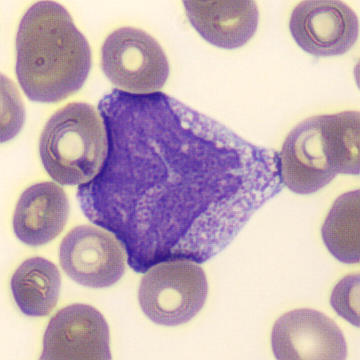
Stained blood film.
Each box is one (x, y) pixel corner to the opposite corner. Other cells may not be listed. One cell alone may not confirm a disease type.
Acute promyelocytic leukemia (AML-M3) cell: (71, 79) to (284, 277)